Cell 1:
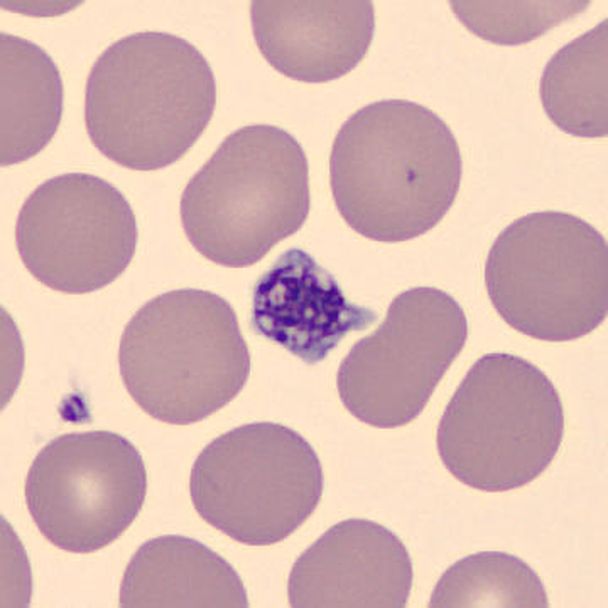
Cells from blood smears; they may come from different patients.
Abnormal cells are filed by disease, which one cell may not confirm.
Giant platelet.
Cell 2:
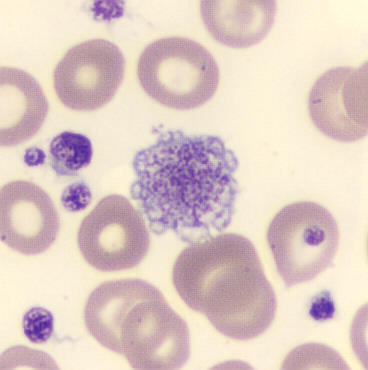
Giant platelet.
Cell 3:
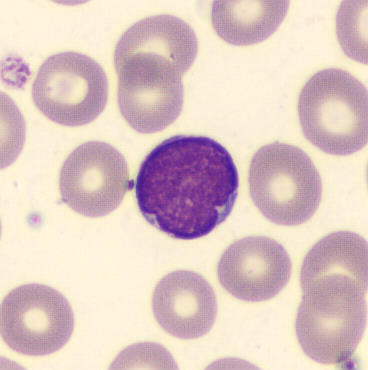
Mantle cell lymphoma cell.
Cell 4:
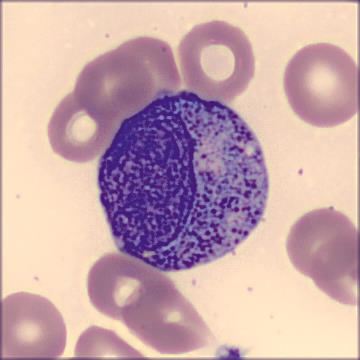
Promyelocyte.